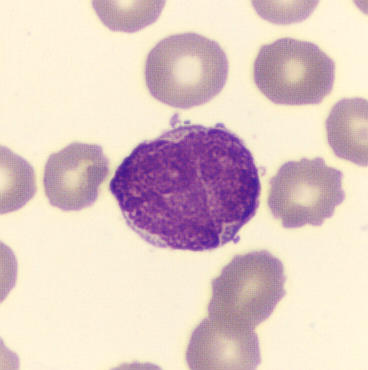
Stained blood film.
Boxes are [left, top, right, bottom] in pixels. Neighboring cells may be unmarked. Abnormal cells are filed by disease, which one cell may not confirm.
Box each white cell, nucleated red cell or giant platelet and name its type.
Acute promyelocytic leukemia (AML-M3) cell: [108, 118, 263, 255]